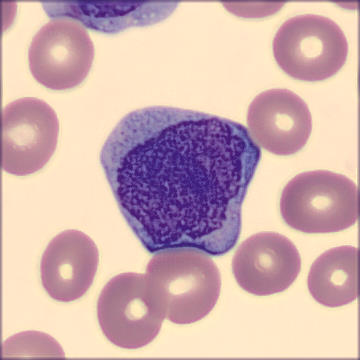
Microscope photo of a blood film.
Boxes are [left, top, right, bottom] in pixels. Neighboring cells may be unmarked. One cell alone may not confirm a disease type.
[99, 104, 262, 257]: acute promyelocytic leukemia (AML-M3) cell